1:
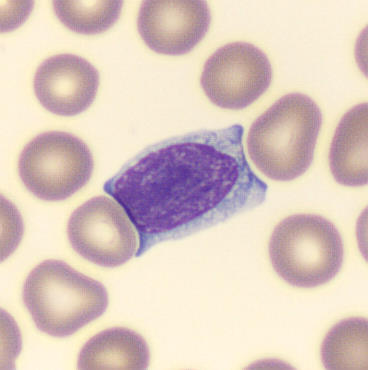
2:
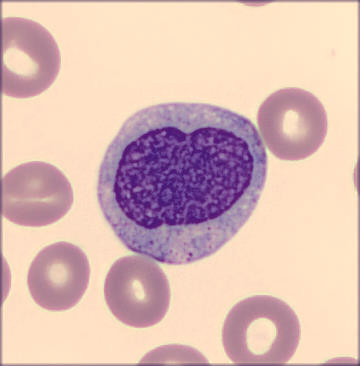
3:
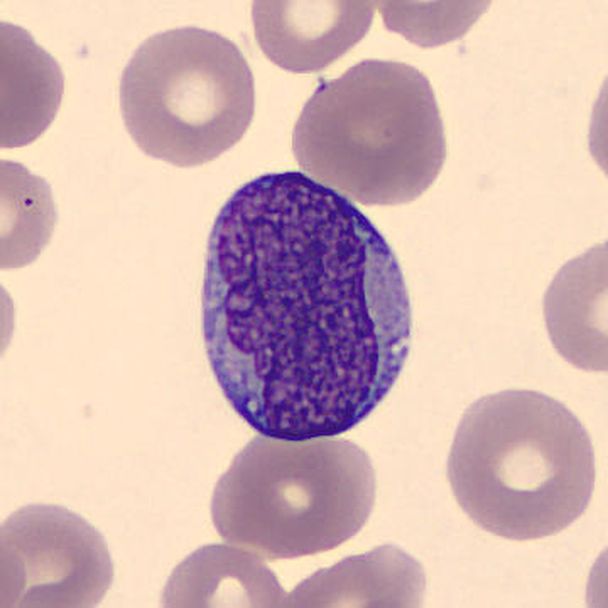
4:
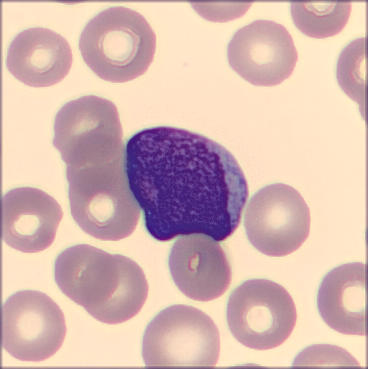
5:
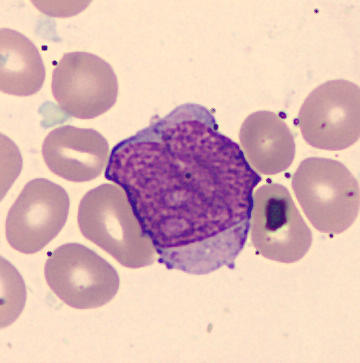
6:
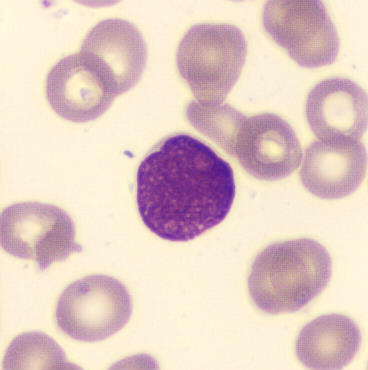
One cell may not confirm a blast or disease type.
Cells from blood smears; they may come from different patients.
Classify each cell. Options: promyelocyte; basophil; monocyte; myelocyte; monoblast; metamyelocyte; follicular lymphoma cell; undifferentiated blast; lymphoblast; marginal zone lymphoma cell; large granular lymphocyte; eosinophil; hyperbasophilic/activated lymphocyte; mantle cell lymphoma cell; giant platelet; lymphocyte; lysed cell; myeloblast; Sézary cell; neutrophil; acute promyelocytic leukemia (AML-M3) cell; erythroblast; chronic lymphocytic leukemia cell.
1: hyperbasophilic/activated lymphocyte
2: monocyte
3: myeloblast
4: lymphoblast
5: myeloblast
6: lymphoblast